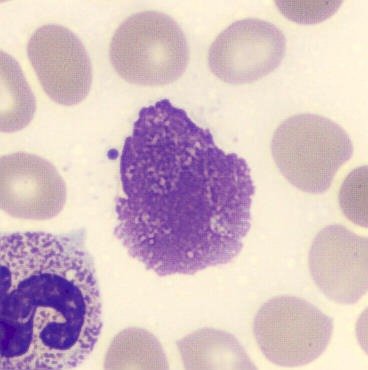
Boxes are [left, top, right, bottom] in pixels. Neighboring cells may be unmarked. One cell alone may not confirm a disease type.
Microscope photo of a blood film.
[110, 99, 257, 278]: lysed cell